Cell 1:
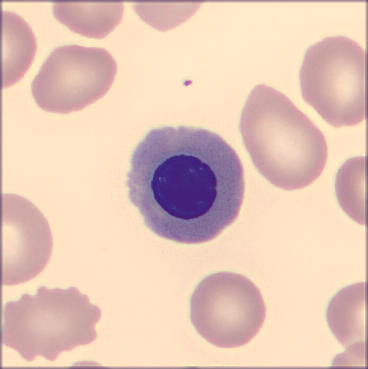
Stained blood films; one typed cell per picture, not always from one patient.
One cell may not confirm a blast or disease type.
Erythroblast.
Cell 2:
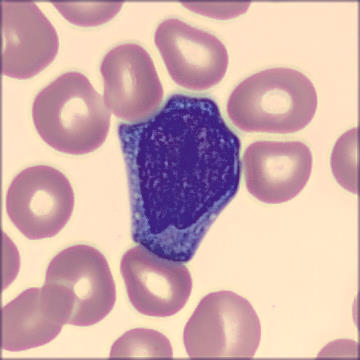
Chronic lymphocytic leukemia cell.
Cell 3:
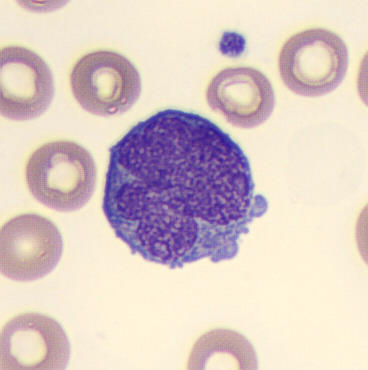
Acute promyelocytic leukemia (AML-M3) cell.
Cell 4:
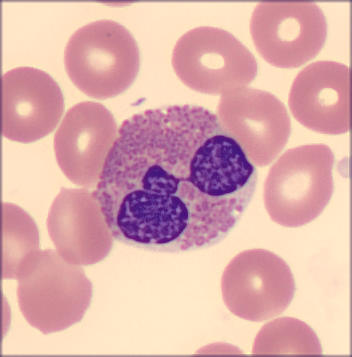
Eosinophil.